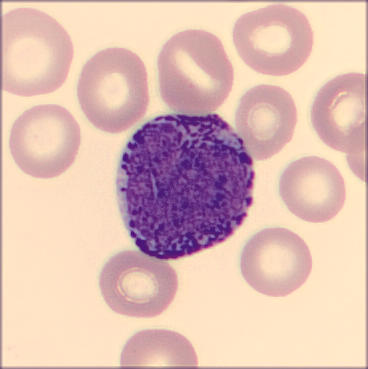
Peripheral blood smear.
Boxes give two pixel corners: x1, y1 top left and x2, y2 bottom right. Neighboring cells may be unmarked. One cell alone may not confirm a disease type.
x1=113 y1=111 x2=256 y2=261: basophil